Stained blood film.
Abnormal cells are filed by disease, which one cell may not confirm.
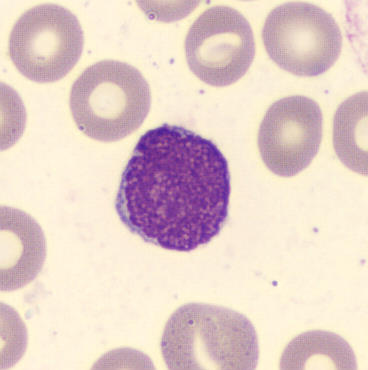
This is a mantle cell lymphoma cell.